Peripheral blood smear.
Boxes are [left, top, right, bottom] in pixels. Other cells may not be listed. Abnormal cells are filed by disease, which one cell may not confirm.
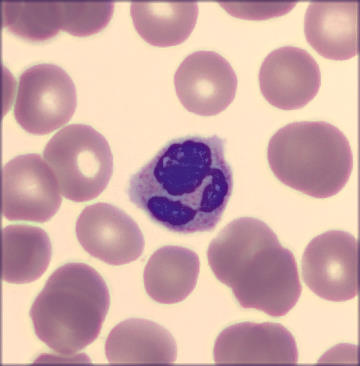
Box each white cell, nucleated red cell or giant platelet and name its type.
Neutrophil: [129, 133, 233, 235]